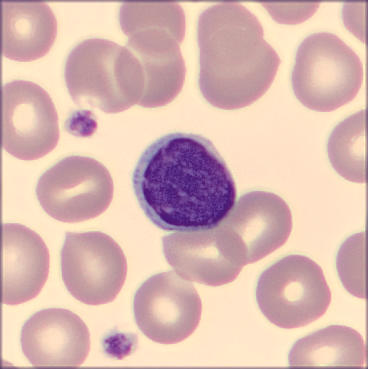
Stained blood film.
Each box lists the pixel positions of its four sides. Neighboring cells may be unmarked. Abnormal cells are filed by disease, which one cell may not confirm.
Chronic lymphocytic leukemia cell: left=132, top=130, right=234, bottom=230